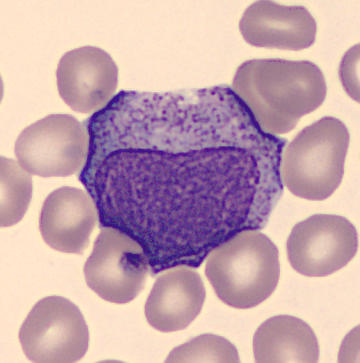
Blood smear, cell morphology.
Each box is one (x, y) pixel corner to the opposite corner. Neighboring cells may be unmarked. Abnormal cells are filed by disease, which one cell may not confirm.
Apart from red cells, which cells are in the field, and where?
Promyelocyte: (79, 82) to (287, 272)